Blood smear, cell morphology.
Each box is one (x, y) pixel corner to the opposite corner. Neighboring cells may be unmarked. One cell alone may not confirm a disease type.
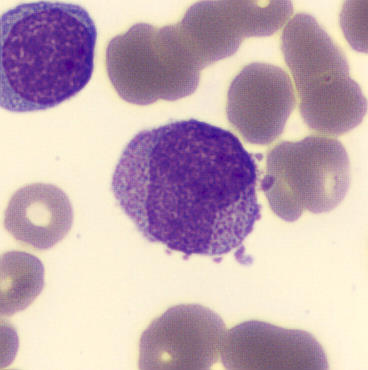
(0, 0) to (98, 114): acute promyelocytic leukemia (AML-M3) cell
(110, 118) to (262, 261): acute promyelocytic leukemia (AML-M3) cell